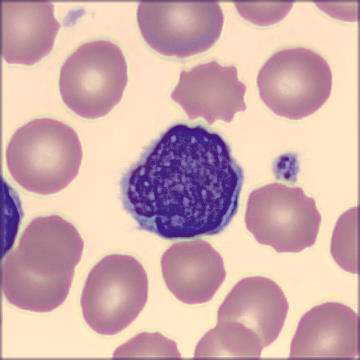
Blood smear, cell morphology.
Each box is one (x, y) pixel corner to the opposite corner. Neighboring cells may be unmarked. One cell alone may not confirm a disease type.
Chronic lymphocytic leukemia cell: (0, 158) to (23, 290)
Chronic lymphocytic leukemia cell: (119, 120) to (245, 242)